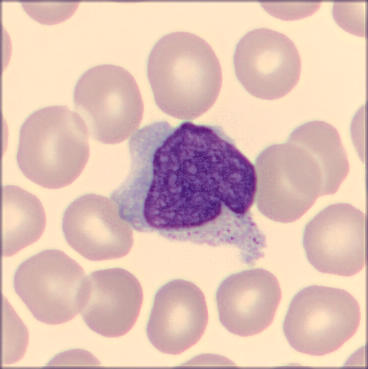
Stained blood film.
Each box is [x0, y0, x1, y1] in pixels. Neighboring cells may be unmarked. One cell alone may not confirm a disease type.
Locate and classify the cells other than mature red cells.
Large granular lymphocyte: [113, 118, 262, 252]